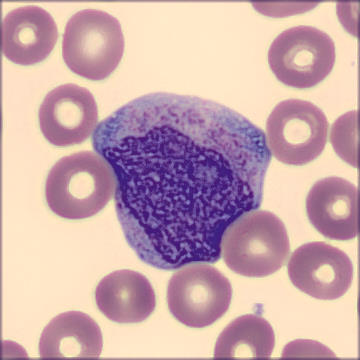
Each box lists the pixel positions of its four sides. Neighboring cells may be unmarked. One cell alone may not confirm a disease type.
Blood smear, cell morphology.
left=91, top=90, right=272, bottom=272: acute promyelocytic leukemia (AML-M3) cell